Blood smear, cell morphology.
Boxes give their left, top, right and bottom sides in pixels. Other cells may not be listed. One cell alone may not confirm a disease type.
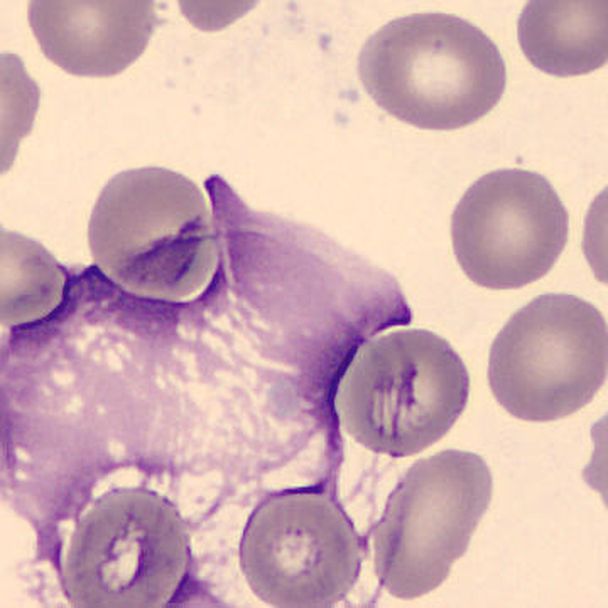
Lysed cell: left=8, top=184, right=435, bottom=601